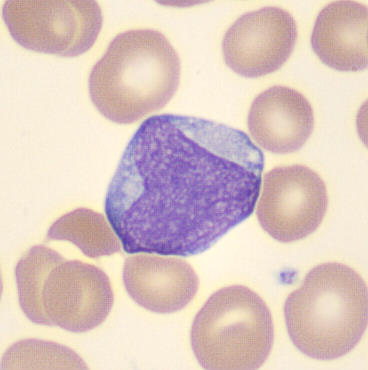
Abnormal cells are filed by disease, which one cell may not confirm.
Blood smear, cell morphology.
This is an undifferentiated blast.